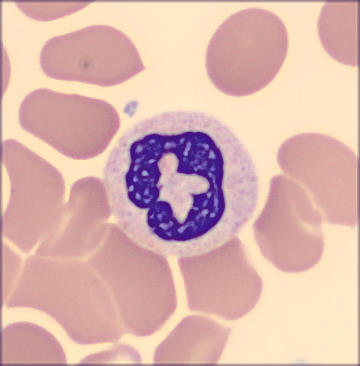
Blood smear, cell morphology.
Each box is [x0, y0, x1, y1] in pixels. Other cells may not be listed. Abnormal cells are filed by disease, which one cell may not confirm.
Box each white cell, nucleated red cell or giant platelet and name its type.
Neutrophil: [103, 106, 259, 258]